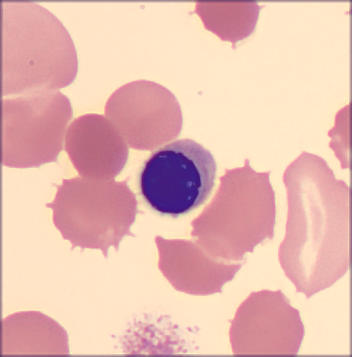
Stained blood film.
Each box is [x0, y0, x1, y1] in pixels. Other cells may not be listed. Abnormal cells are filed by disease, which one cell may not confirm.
[137, 137, 218, 216]: erythroblast